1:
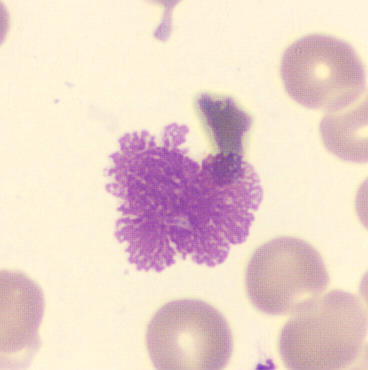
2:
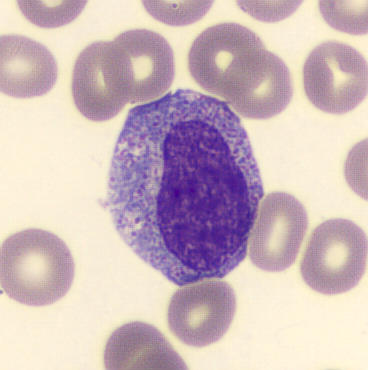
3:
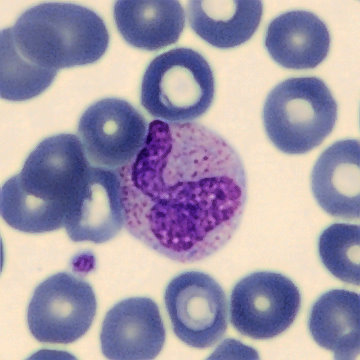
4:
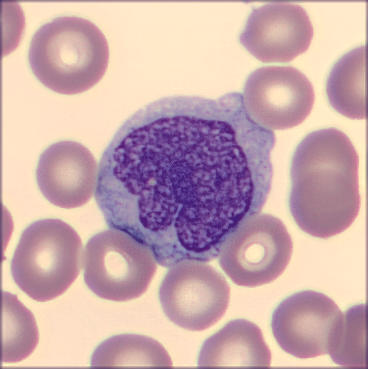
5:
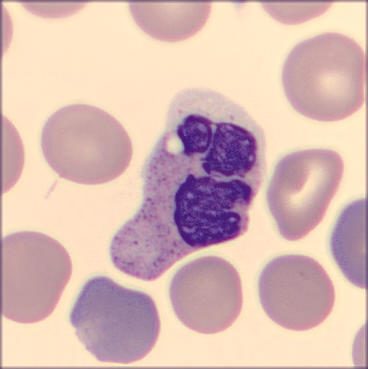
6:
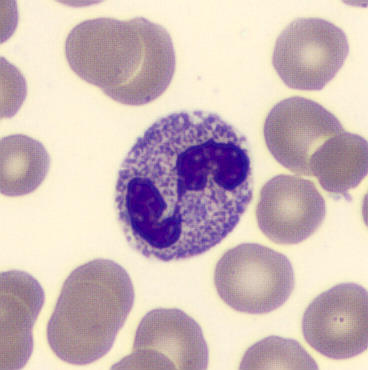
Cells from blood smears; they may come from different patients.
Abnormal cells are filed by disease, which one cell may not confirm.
1: lysed cell
2: promyelocyte
3: neutrophil
4: monocyte
5: neutrophil
6: neutrophil